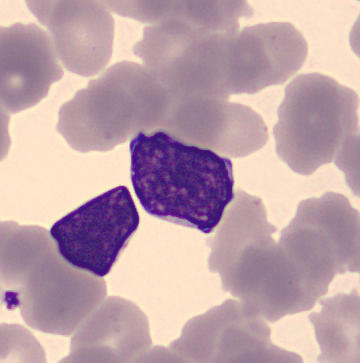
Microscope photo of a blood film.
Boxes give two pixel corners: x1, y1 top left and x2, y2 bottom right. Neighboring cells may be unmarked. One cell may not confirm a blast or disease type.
Follicular lymphoma cell: x1=49 y1=183 x2=140 y2=276
Follicular lymphoma cell: x1=127 y1=126 x2=234 y2=232